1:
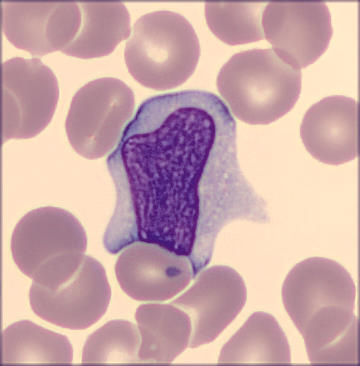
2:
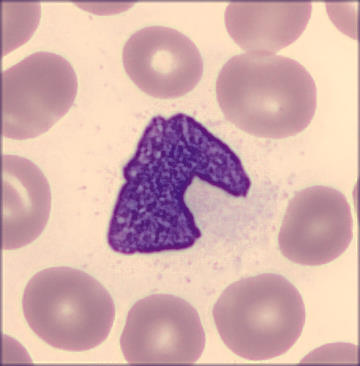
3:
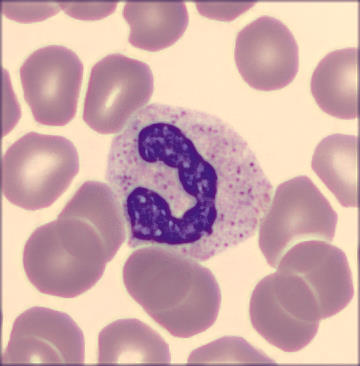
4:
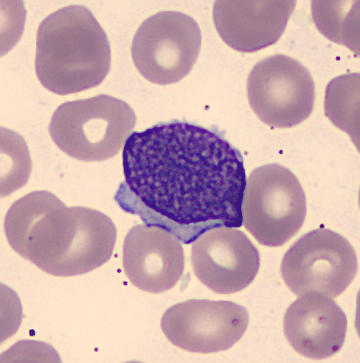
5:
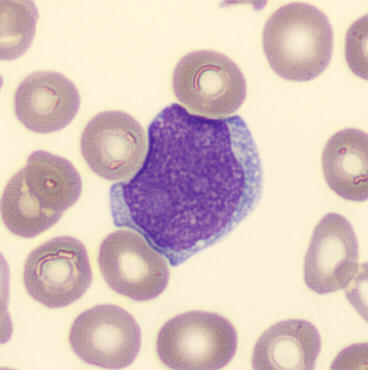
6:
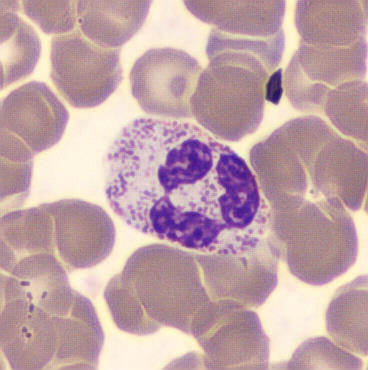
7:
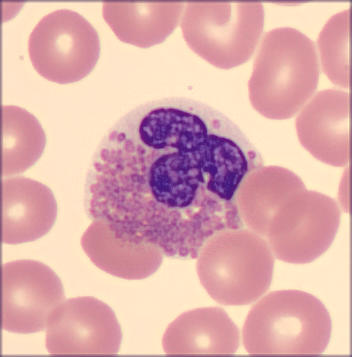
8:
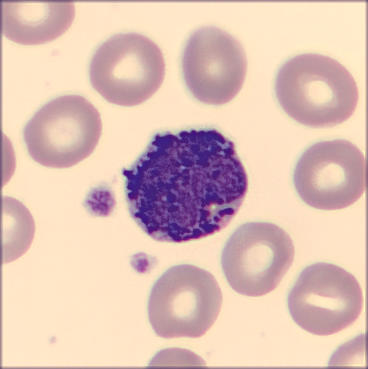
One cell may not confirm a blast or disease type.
Stained blood films; one typed cell per picture, not always from one patient.
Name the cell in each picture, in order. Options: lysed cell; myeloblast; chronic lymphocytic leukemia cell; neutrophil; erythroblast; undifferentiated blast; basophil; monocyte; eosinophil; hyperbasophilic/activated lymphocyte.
1: hyperbasophilic/activated lymphocyte
2: lysed cell
3: neutrophil
4: myeloblast
5: undifferentiated blast
6: neutrophil
7: eosinophil
8: basophil